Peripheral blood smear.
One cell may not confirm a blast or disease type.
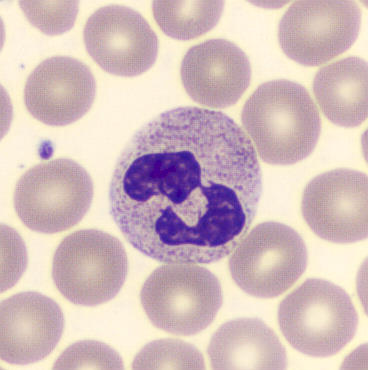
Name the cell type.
Neutrophil.